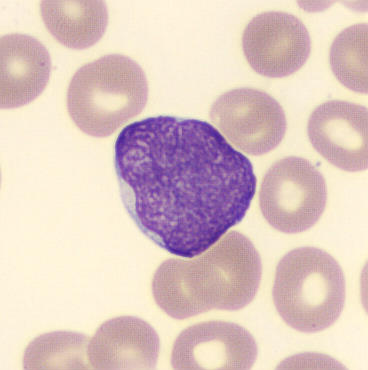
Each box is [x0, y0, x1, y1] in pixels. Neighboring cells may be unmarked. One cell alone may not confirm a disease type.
Microscope photo of a blood film.
Mantle cell lymphoma cell: [112, 113, 257, 259]